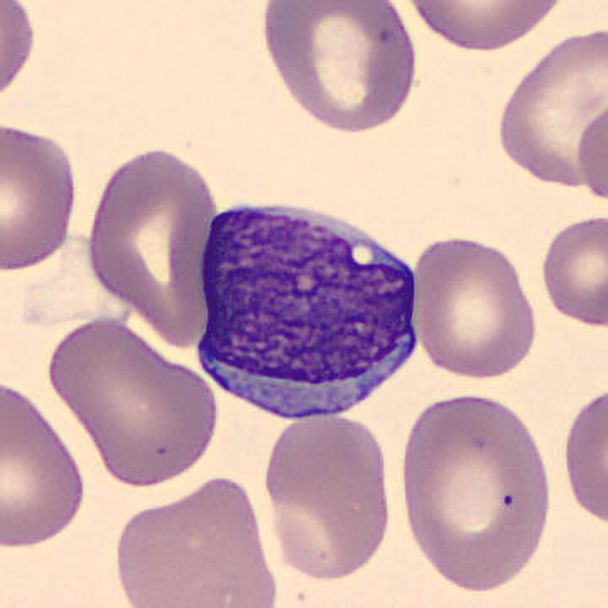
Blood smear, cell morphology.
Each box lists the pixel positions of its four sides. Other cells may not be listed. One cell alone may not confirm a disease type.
left=194, top=201, right=420, bottom=423: myeloblast